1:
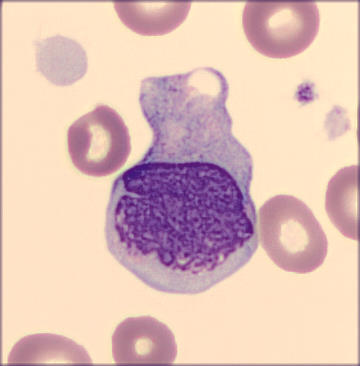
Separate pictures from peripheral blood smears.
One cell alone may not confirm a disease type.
Monocyte.
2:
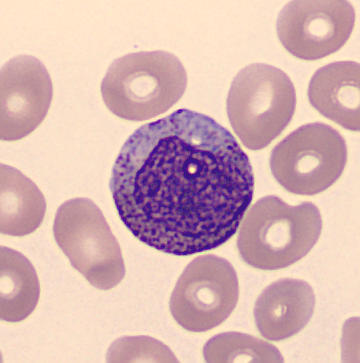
Myelocyte.
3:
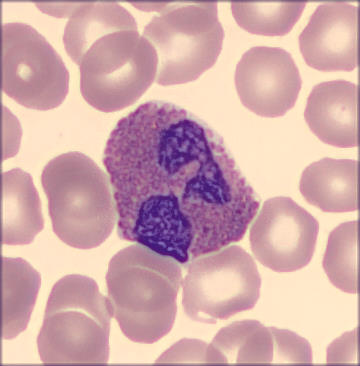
Eosinophil.